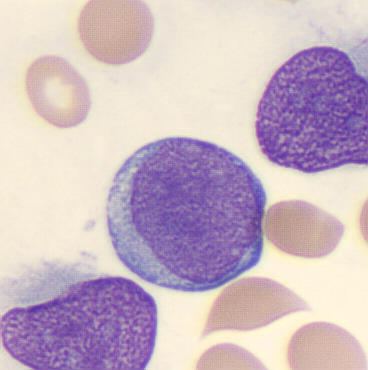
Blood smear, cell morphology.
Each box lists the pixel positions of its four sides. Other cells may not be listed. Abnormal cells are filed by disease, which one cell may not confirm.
Lysed cell: left=3, top=254, right=170, bottom=370
Myeloblast: left=102, top=133, right=269, bottom=296
Lysed cell: left=265, top=34, right=368, bottom=157
3 cells are marked: lysed cell (2) and myeloblast (1).